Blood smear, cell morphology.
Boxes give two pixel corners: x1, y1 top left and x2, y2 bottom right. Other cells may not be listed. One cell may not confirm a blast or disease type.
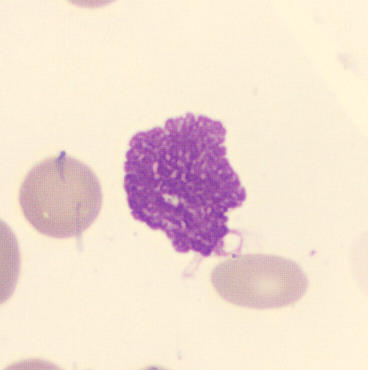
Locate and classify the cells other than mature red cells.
Lysed cell: x1=120 y1=109 x2=247 y2=278